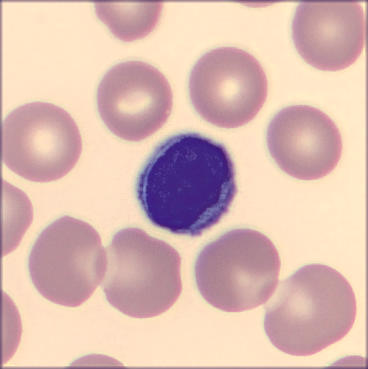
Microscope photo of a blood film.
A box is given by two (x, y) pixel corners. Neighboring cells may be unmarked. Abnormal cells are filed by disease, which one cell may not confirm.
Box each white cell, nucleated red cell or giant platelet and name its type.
Lymphocyte: (134, 129)-(238, 237)